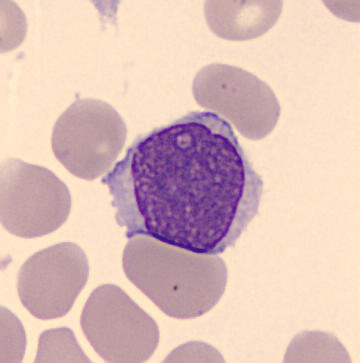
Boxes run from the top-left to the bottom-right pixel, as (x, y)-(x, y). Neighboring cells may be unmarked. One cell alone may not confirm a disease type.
Stained blood film.
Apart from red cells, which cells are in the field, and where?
Mantle cell lymphoma cell: (104, 110)-(262, 257)